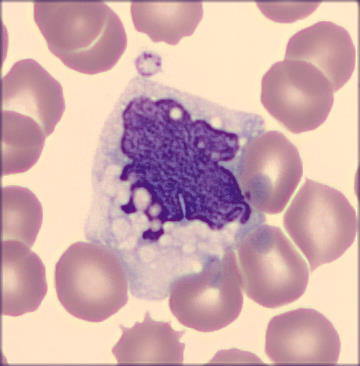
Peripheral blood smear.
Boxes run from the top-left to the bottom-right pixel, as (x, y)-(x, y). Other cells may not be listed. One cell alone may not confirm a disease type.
Monocyte: (84, 76)-(255, 302)